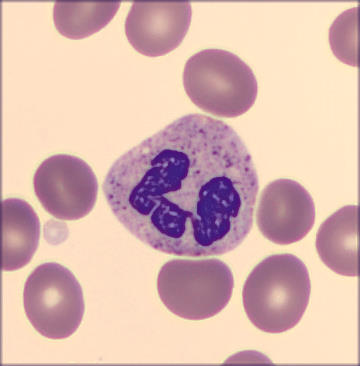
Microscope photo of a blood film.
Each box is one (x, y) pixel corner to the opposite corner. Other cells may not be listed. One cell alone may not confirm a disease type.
Neutrophil: (103, 114) to (259, 259)